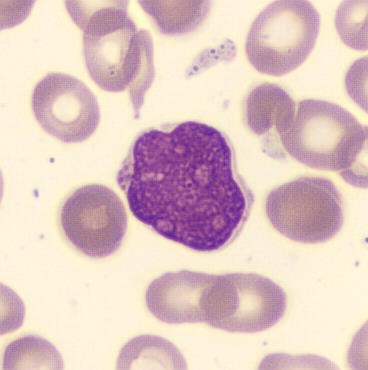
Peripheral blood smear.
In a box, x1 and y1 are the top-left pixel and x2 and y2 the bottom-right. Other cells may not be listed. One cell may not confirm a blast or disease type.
x1=117 y1=118 x2=254 y2=253: lymphoblast